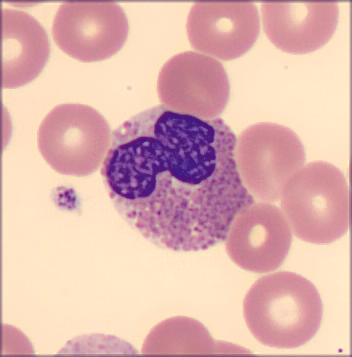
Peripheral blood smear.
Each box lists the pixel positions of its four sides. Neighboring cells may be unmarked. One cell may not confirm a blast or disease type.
Eosinophil: left=102, top=103, right=249, bottom=252